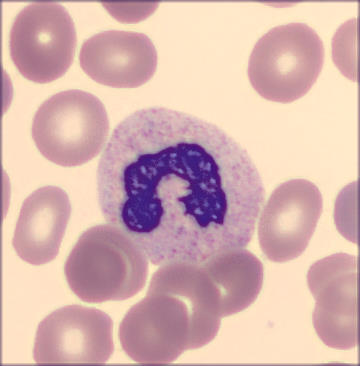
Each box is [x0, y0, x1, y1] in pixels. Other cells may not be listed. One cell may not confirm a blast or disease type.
Blood smear, cell morphology.
Neutrophil: [93, 105, 263, 270]